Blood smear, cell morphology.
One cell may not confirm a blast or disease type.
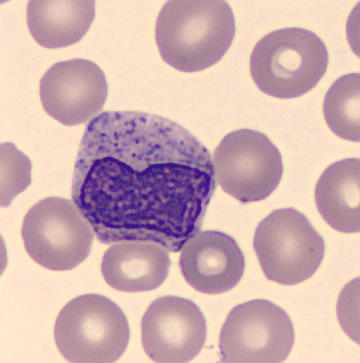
This is a metamyelocyte.